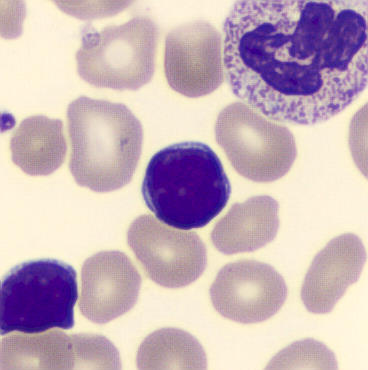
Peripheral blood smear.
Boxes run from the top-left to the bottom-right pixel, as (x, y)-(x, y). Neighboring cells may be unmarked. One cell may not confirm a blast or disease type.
Chronic lymphocytic leukemia cell: (0, 255)-(81, 334)
Chronic lymphocytic leukemia cell: (140, 137)-(232, 229)
Neutrophil: (209, 0)-(366, 125)
3 cells are marked: chronic lymphocytic leukemia cell (2) and neutrophil (1).